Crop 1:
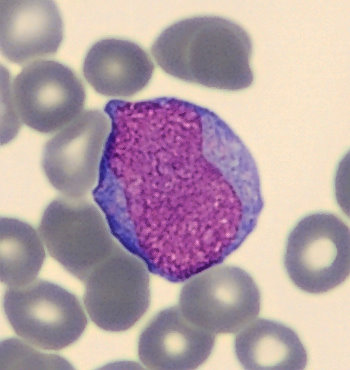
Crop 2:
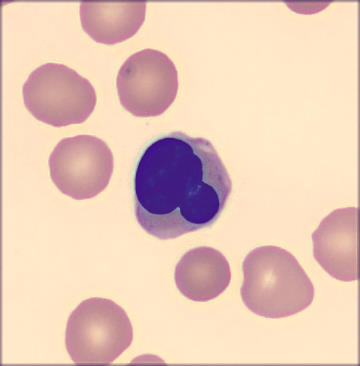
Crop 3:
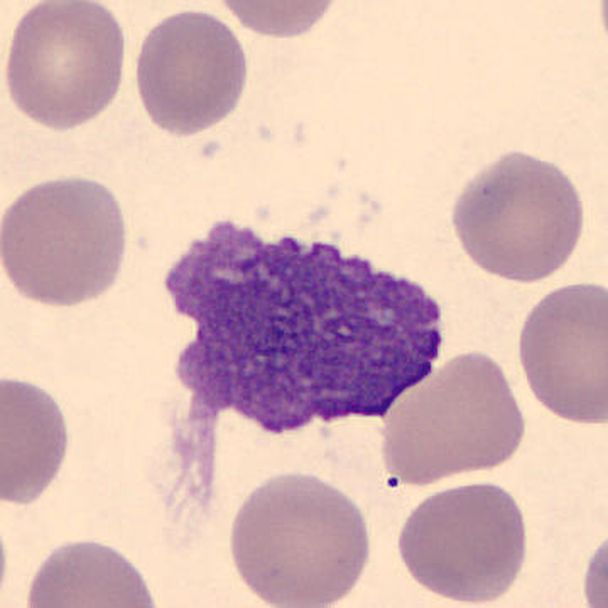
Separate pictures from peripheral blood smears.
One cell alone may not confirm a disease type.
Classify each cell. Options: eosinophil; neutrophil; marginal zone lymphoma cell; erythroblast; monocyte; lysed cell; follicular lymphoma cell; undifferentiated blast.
Crop 1: undifferentiated blast
Crop 2: erythroblast
Crop 3: lysed cell